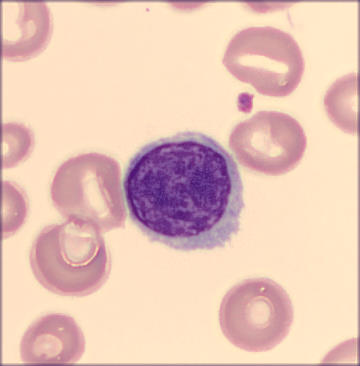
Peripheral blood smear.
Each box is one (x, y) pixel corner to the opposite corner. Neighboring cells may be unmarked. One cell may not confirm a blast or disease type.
(121, 129) to (245, 254): chronic lymphocytic leukemia cell